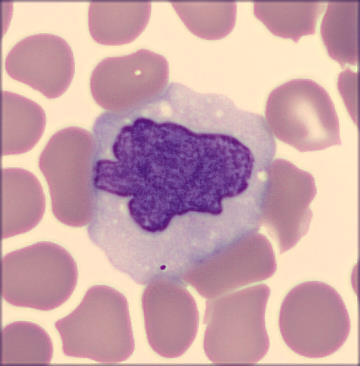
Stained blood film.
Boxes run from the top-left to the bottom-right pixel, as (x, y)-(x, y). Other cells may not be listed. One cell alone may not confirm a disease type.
Monocyte: (85, 81)-(269, 291)